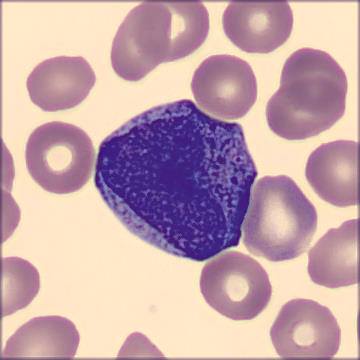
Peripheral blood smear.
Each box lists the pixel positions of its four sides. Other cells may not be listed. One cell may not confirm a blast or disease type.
left=93, top=98, right=258, bottom=263: acute promyelocytic leukemia (AML-M3) cell